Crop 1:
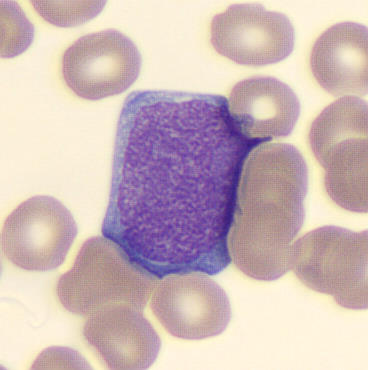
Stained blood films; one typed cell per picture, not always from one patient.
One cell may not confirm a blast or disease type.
Undifferentiated blast.
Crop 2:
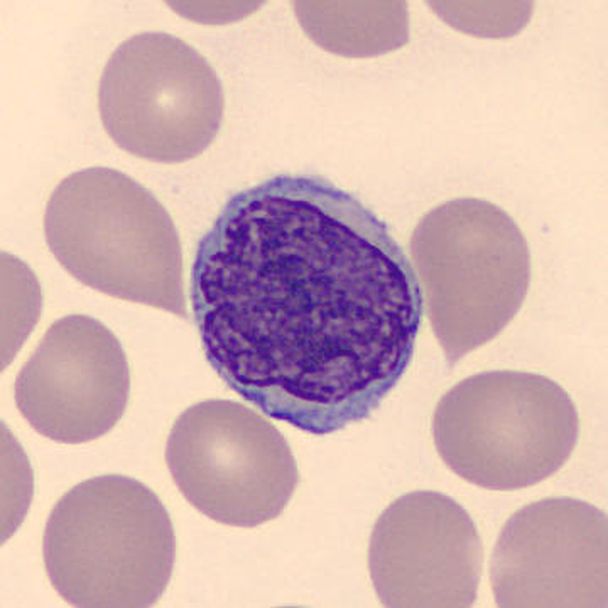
Marginal zone lymphoma cell.
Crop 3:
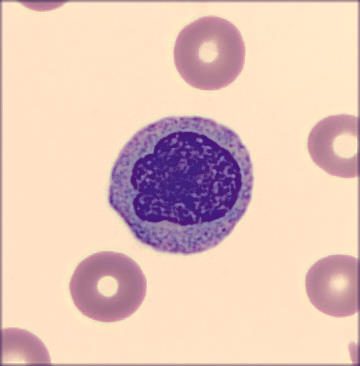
Monocyte.
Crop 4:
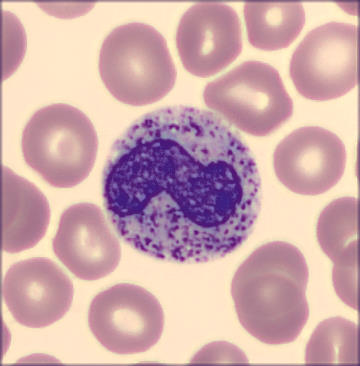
Neutrophil.
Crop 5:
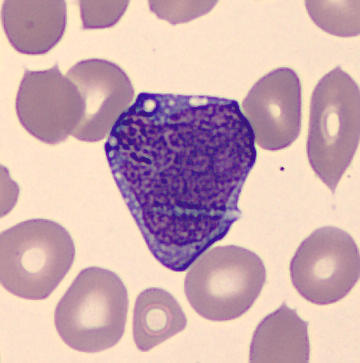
Myeloblast.
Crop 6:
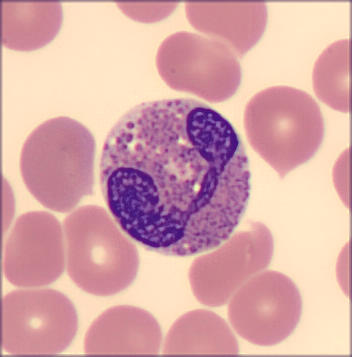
Eosinophil.